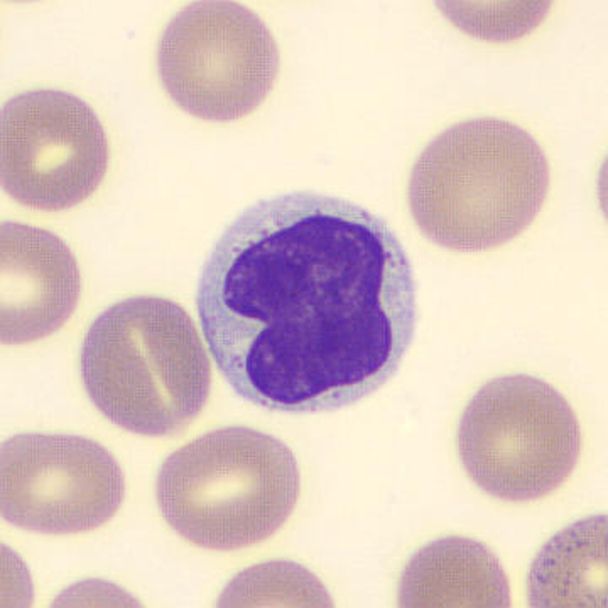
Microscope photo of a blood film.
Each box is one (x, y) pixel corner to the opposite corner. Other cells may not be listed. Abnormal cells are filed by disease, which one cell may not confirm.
(194, 185) to (422, 419): lymphocyte